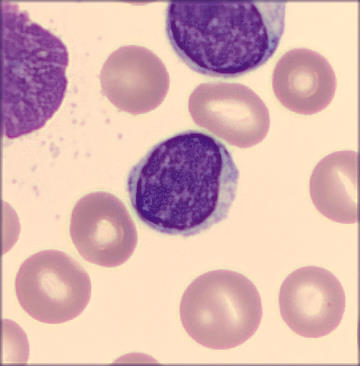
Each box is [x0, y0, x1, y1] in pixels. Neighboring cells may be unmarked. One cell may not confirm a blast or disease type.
Blood smear, cell morphology.
Chronic lymphocytic leukemia cell: [125, 128, 239, 238]